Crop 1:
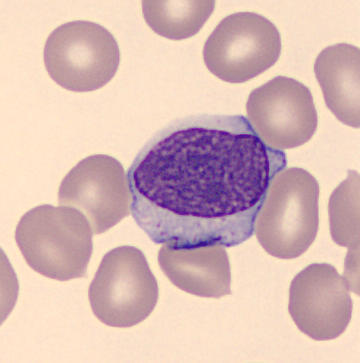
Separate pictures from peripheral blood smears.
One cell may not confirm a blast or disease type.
Hyperbasophilic/activated lymphocyte.
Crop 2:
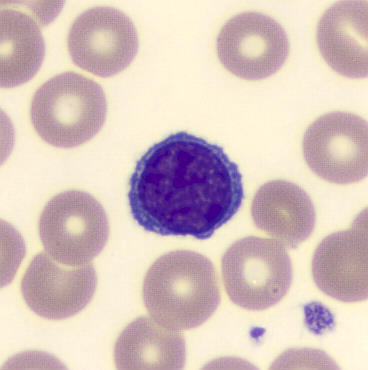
Lymphocyte.